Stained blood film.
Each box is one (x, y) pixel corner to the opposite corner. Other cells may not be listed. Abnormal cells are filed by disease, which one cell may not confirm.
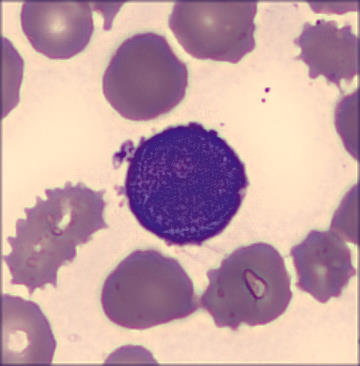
(123, 119) to (249, 248): acute promyelocytic leukemia (AML-M3) cell